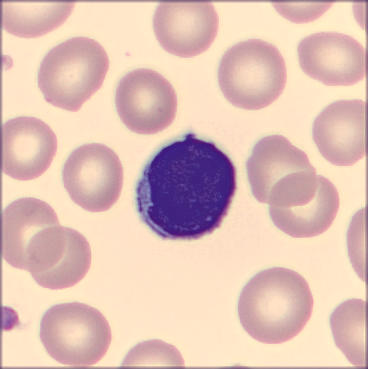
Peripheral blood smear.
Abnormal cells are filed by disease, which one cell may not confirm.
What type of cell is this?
Sézary cell.